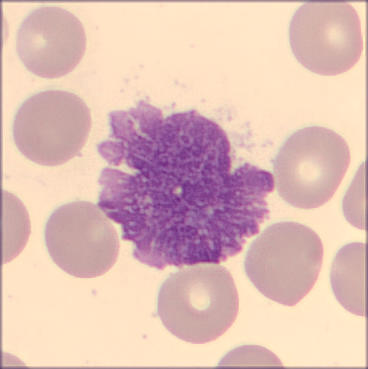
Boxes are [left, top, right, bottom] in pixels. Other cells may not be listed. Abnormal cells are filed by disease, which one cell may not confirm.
Blood smear, cell morphology.
Lysed cell: [96, 103, 270, 270]